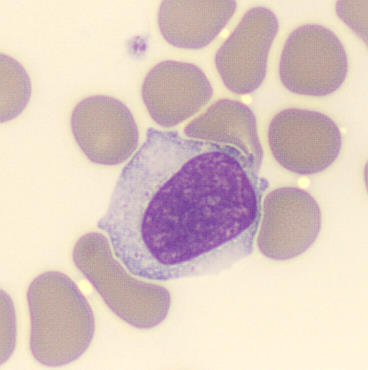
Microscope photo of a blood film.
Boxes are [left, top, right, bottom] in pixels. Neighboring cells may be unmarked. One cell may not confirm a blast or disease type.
Large granular lymphocyte: [97, 124, 263, 285]